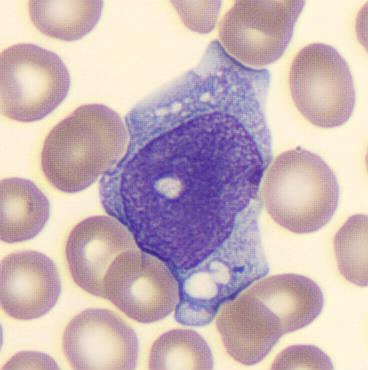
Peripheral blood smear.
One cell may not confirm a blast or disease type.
Classified as a monoblast.